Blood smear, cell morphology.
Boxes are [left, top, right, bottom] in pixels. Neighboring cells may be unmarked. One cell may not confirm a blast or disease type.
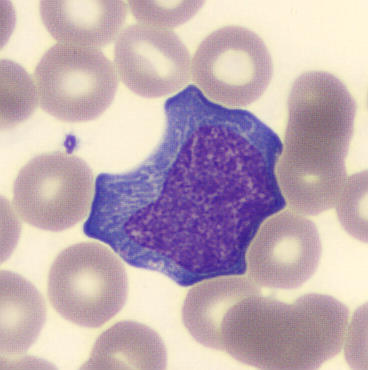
Hyperbasophilic/activated lymphocyte: [86, 86, 284, 289]